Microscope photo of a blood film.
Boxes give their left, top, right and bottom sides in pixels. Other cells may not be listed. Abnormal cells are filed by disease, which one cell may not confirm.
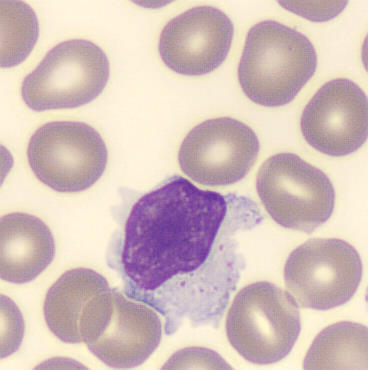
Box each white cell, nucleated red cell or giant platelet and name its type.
Large granular lymphocyte: left=110, top=173, right=249, bottom=333